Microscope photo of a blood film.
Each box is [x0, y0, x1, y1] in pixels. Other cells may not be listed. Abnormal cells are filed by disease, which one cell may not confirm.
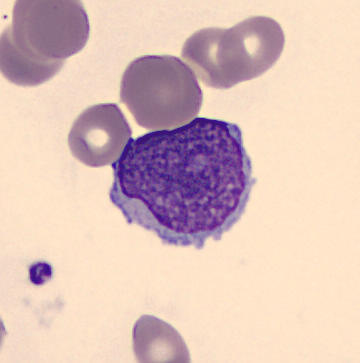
[108, 115, 256, 251]: lymphoblast